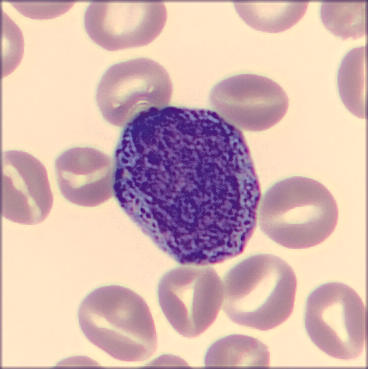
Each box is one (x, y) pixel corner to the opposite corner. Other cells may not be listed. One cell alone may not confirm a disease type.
Peripheral blood smear.
Myelocyte: (111, 105) to (261, 266)